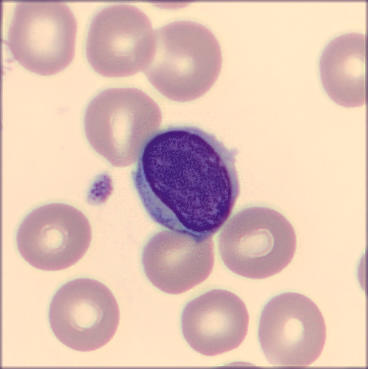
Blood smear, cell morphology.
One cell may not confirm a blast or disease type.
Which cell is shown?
Lymphocyte.